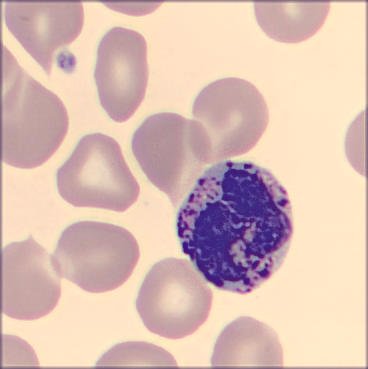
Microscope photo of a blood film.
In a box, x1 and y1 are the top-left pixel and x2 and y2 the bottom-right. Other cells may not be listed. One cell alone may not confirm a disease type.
Basophil: x1=173 y1=160 x2=295 y2=295